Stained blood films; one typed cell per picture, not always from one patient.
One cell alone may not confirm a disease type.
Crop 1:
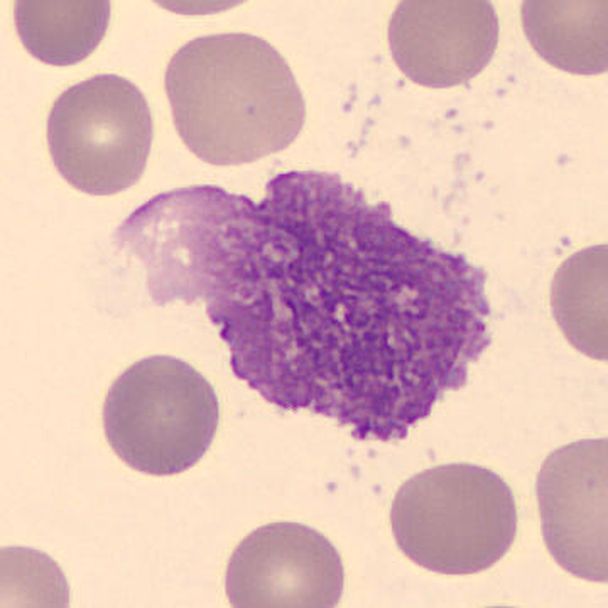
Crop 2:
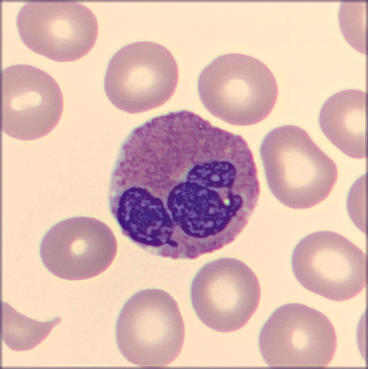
Crop 1: lysed cell
Crop 2: eosinophil